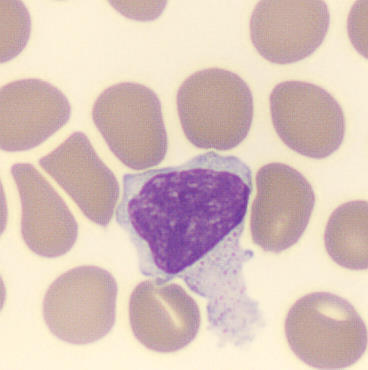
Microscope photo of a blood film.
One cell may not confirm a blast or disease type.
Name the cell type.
This is a large granular lymphocyte.